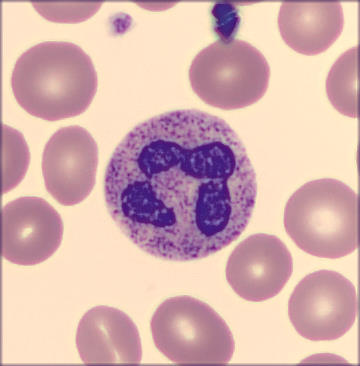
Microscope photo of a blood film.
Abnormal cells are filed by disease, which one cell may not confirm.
Neutrophil.